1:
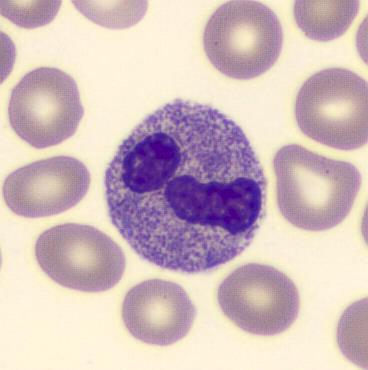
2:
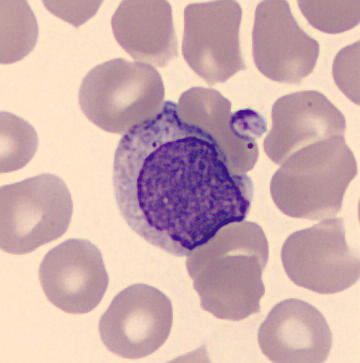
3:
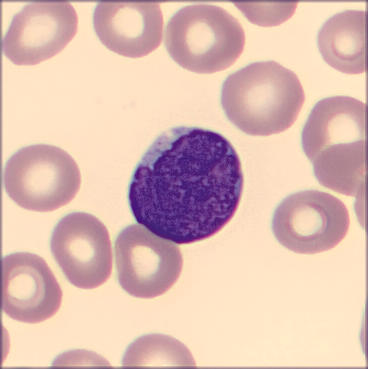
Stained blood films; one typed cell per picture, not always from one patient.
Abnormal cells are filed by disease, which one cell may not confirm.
1: neutrophil
2: myelocyte
3: lymphoblast